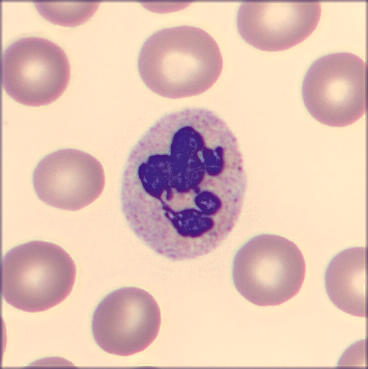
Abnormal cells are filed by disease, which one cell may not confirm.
Stained blood film.
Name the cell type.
The cell is a neutrophil.